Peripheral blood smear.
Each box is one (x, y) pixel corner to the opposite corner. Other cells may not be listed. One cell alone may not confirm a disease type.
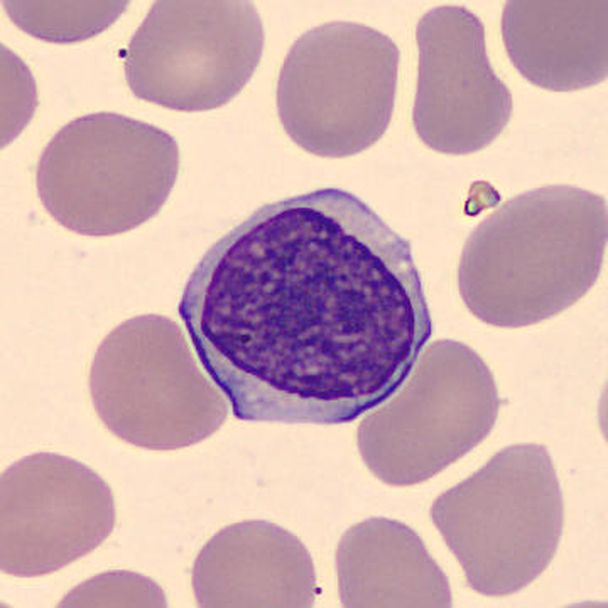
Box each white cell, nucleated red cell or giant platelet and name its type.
Marginal zone lymphoma cell: (178, 185) to (434, 428)